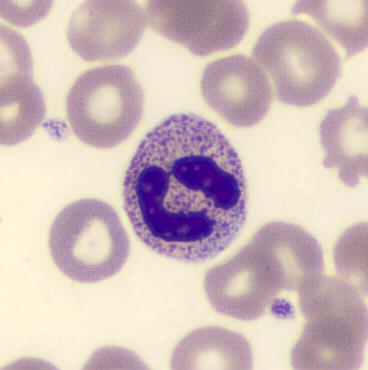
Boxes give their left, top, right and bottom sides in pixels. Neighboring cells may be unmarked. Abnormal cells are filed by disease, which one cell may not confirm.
Microscope photo of a blood film.
Neutrophil: left=122, top=111, right=252, bottom=264